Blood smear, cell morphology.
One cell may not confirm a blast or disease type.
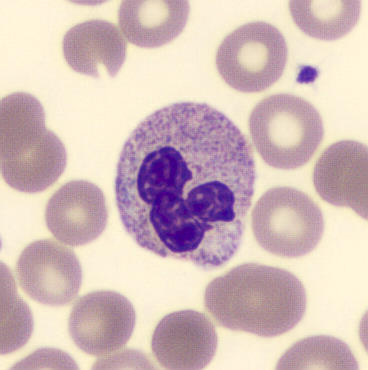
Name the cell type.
Neutrophil.